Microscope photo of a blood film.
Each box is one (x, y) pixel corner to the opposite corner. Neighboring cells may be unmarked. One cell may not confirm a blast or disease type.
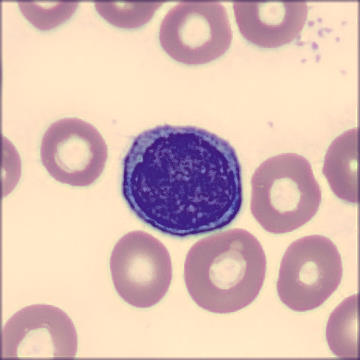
Lymphocyte: (119, 122) to (244, 238)